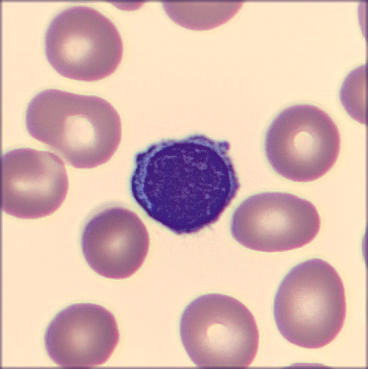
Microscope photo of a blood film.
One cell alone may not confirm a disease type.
Classified as a lymphocyte.